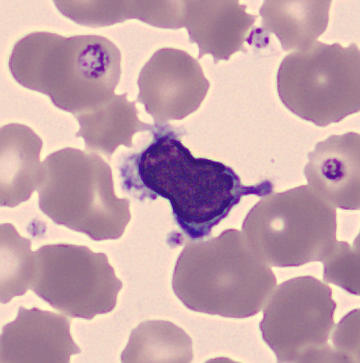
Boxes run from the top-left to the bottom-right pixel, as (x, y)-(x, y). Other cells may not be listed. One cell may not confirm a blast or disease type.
Microscope photo of a blood film.
Lymphoblast: (108, 103)-(207, 207)